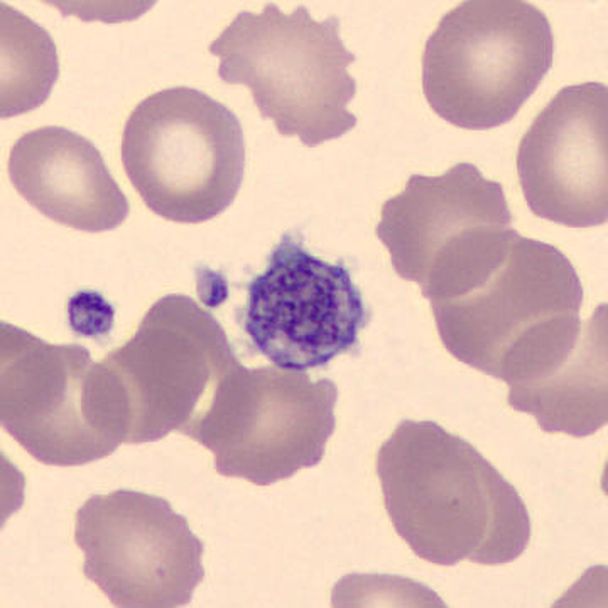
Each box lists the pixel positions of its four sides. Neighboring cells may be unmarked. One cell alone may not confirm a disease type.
Stained blood film.
left=242, top=239, right=370, bottom=373: giant platelet